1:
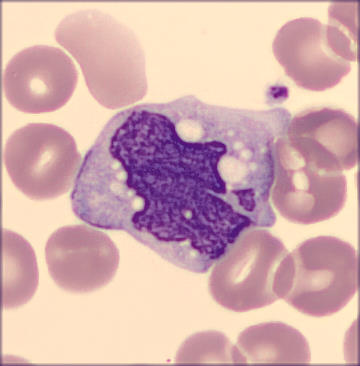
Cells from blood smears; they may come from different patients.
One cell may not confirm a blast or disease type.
Monocyte.
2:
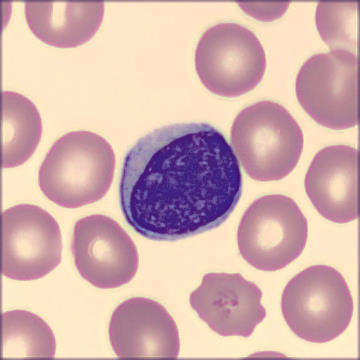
Chronic lymphocytic leukemia cell.
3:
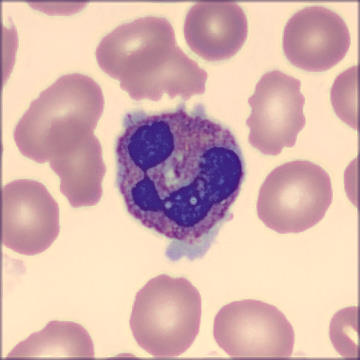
Eosinophil.